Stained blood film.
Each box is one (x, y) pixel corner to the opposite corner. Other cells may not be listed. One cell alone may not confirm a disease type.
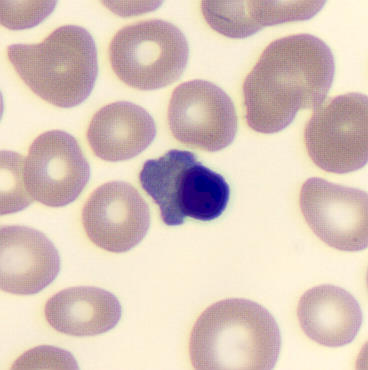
(136, 146) to (235, 224): erythroblast